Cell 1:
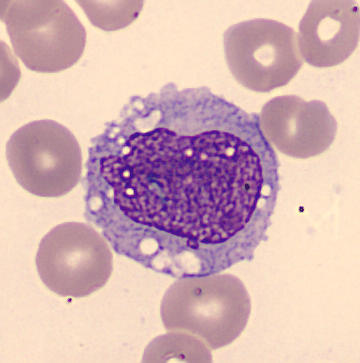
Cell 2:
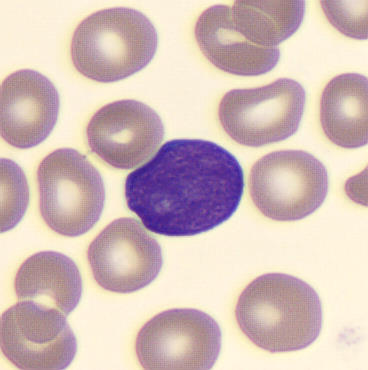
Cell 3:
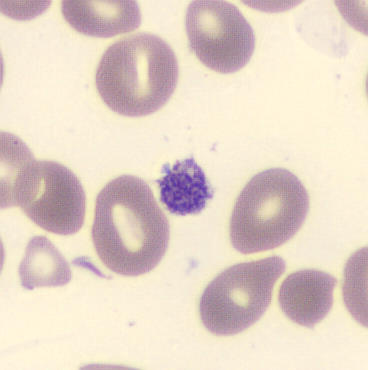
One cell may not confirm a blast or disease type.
Stained blood films; one typed cell per picture, not always from one patient.
Cell 1: monoblast
Cell 2: lymphoblast
Cell 3: giant platelet